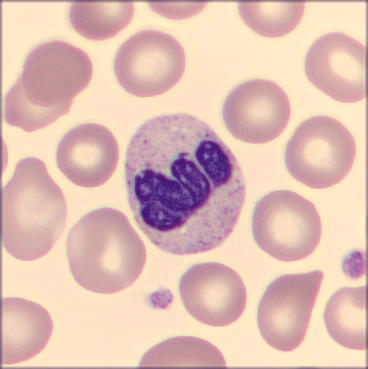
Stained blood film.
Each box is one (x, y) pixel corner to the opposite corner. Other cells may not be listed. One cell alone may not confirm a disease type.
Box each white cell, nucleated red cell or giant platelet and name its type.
Neutrophil: (123, 111) to (246, 256)